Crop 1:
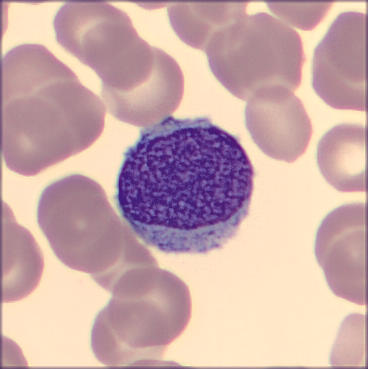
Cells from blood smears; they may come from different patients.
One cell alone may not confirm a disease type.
Monocyte.
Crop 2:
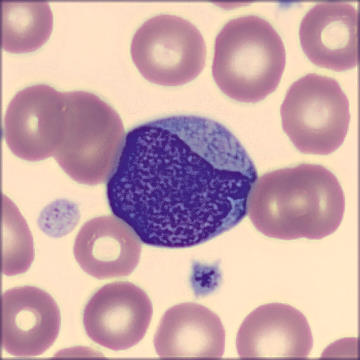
Myeloblast.